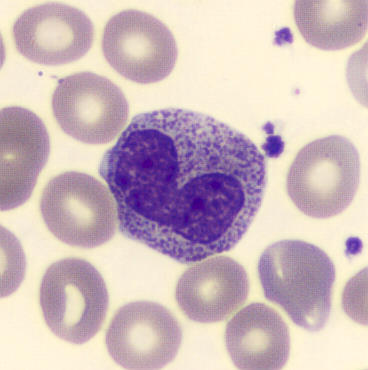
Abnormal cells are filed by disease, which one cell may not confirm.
Stained blood film.
Metamyelocyte.